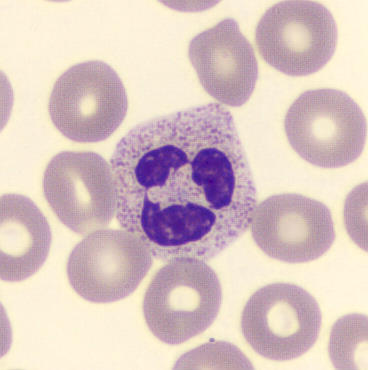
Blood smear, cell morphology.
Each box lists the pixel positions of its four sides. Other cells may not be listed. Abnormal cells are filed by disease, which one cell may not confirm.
Neutrophil: left=107, top=101, right=258, bottom=263